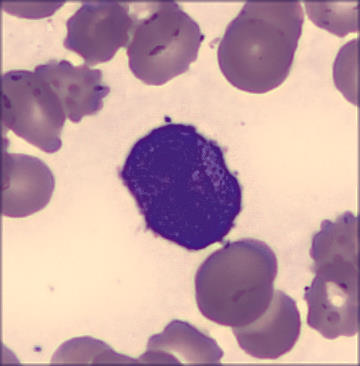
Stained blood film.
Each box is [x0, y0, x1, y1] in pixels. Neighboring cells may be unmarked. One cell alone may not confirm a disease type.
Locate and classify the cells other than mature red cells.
Acute promyelocytic leukemia (AML-M3) cell: [118, 121, 244, 251]